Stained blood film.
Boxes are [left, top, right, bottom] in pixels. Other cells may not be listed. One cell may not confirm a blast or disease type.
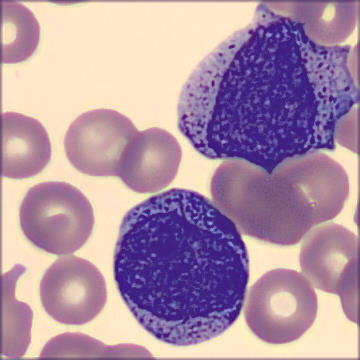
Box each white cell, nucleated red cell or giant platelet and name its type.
Acute promyelocytic leukemia (AML-M3) cell: [111, 188, 251, 346]
Acute promyelocytic leukemia (AML-M3) cell: [175, 5, 351, 174]